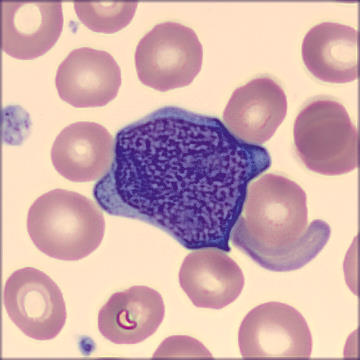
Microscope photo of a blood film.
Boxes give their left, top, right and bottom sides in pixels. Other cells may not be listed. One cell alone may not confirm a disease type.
left=92, top=102, right=268, bottom=250: lymphoblast